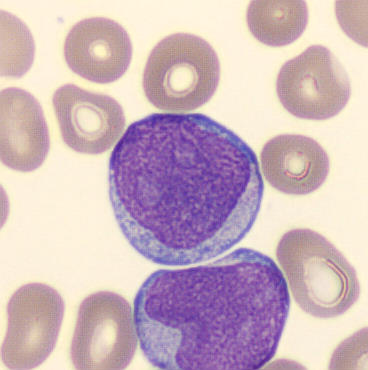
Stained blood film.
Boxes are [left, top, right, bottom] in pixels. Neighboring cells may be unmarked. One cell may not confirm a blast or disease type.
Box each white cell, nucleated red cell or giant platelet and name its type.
Monoblast: [104, 110, 267, 269]
Monoblast: [130, 246, 293, 370]